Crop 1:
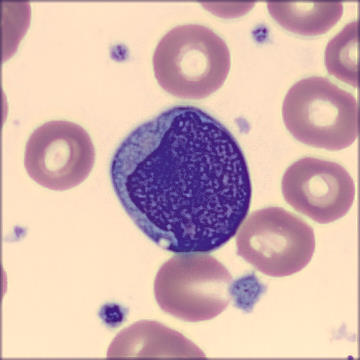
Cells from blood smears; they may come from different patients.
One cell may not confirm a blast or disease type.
Myeloblast.
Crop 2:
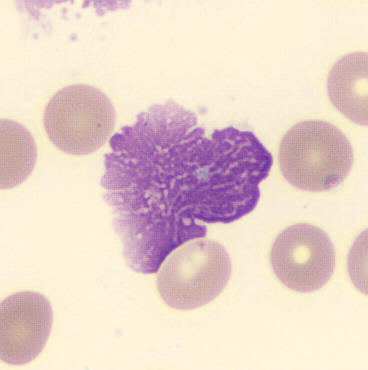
Lysed cell.
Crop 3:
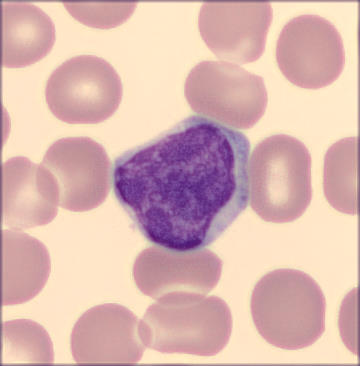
Chronic lymphocytic leukemia cell.
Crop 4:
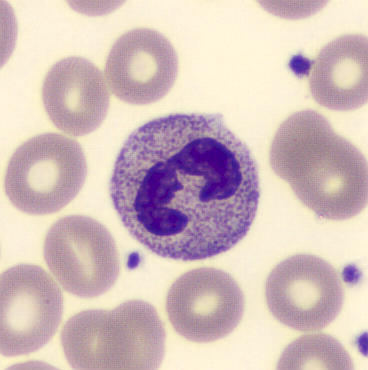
Neutrophil.
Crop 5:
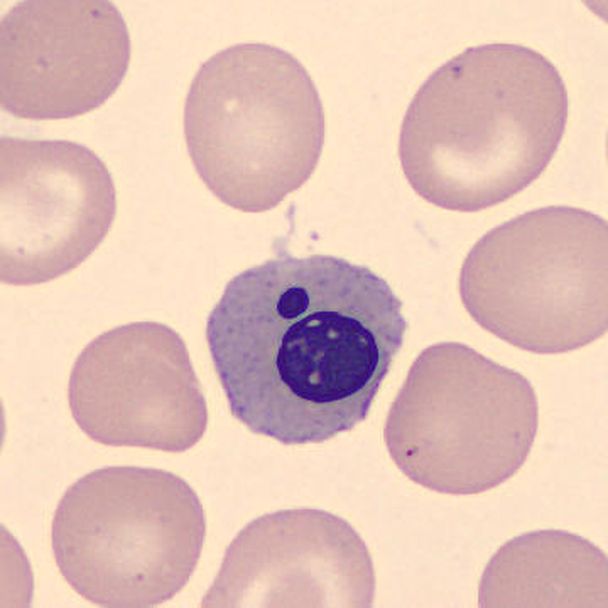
Erythroblast.
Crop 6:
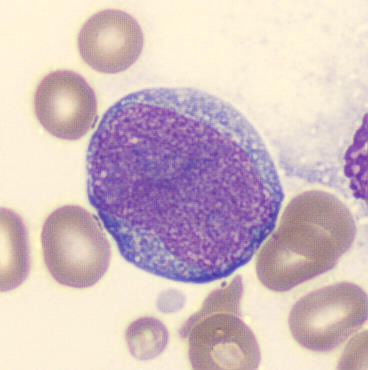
Monoblast.
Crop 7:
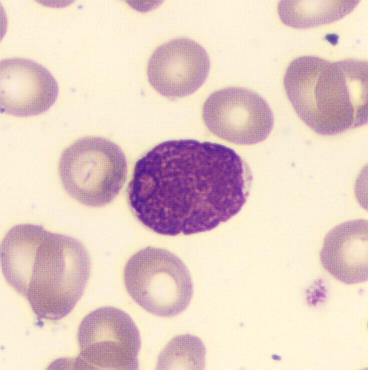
Lymphoblast.
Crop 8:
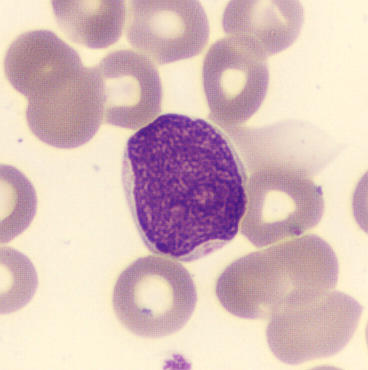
Myeloblast.